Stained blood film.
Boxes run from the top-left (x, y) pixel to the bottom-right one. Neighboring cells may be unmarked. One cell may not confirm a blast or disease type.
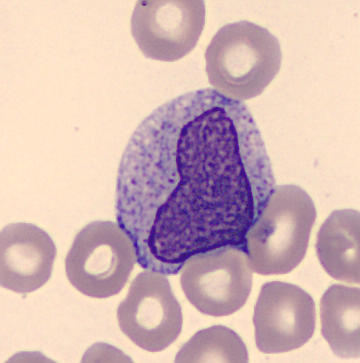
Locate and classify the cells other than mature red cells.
Metamyelocyte: (113, 86) to (274, 275)